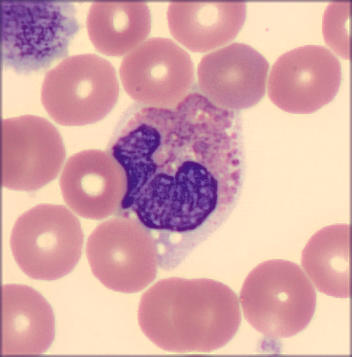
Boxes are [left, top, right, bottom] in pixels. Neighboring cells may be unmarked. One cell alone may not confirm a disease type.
Blood smear, cell morphology.
[0, 1, 81, 72]: eosinophil
[105, 94, 247, 269]: eosinophil